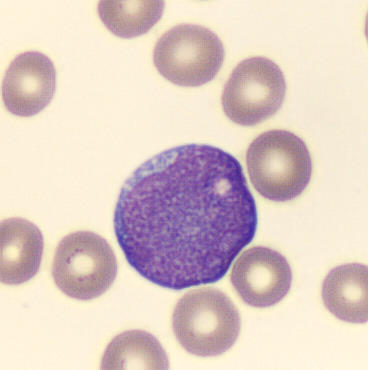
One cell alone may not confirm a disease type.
Blood smear, cell morphology.
This is an undifferentiated blast.